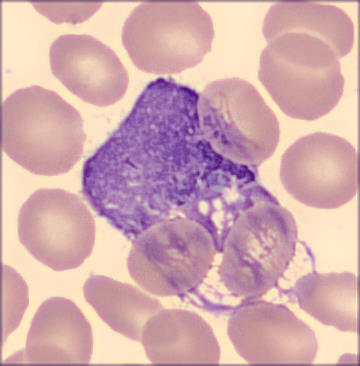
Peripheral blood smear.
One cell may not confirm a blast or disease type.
Cell type: lysed cell.